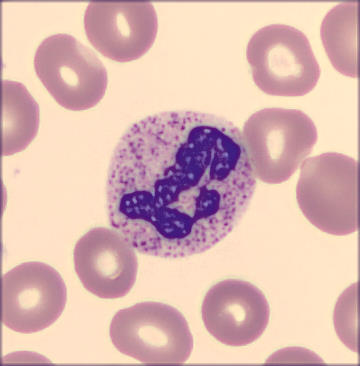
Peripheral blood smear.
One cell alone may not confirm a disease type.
The cell is a neutrophil.